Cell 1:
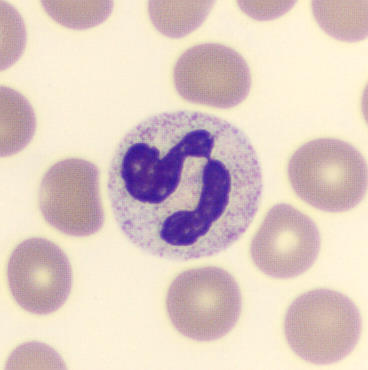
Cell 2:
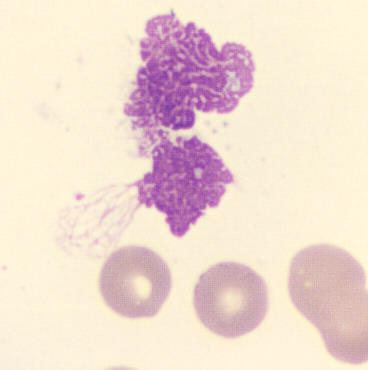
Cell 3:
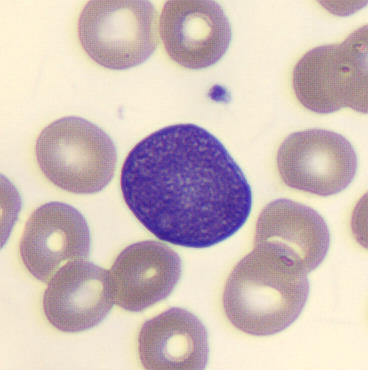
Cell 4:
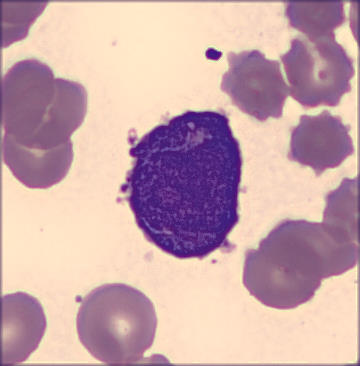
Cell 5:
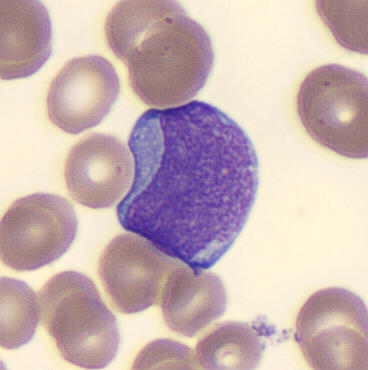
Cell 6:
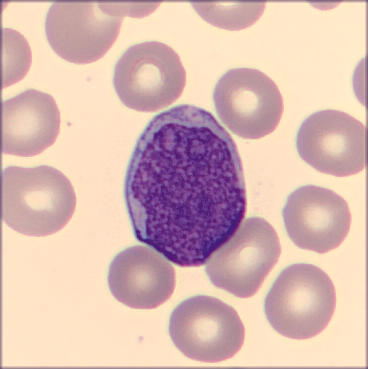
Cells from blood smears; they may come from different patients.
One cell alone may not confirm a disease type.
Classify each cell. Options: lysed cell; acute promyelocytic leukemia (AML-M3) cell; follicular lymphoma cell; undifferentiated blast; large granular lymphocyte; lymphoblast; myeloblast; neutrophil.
Cell 1: neutrophil
Cell 2: lysed cell
Cell 3: undifferentiated blast
Cell 4: acute promyelocytic leukemia (AML-M3) cell
Cell 5: myeloblast
Cell 6: myeloblast